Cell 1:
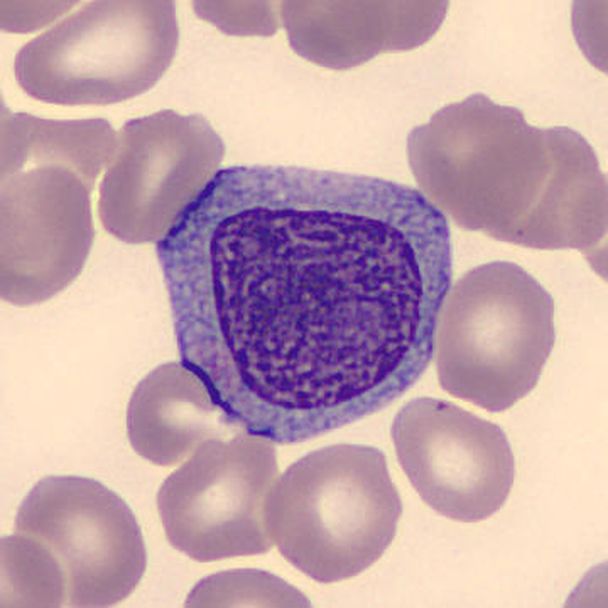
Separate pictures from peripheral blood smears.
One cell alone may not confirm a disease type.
Monoblast.
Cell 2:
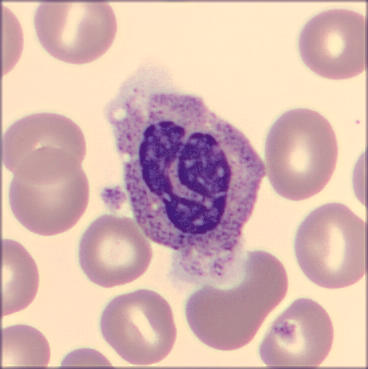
Neutrophil.
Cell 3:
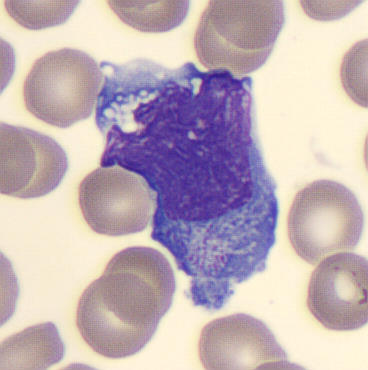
Hyperbasophilic/activated lymphocyte.
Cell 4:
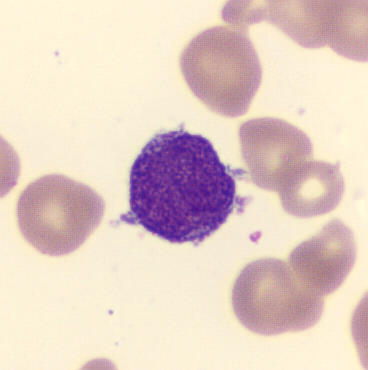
Acute promyelocytic leukemia (AML-M3) cell.